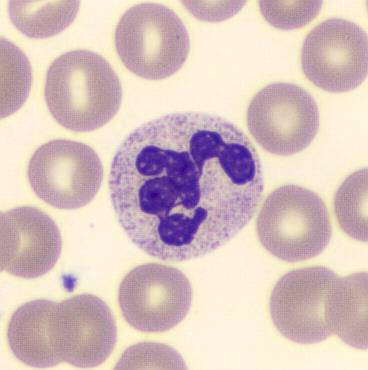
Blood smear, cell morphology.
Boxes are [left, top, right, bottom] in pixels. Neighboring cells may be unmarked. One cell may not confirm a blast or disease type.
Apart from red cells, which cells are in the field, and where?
Neutrophil: [106, 108, 266, 264]